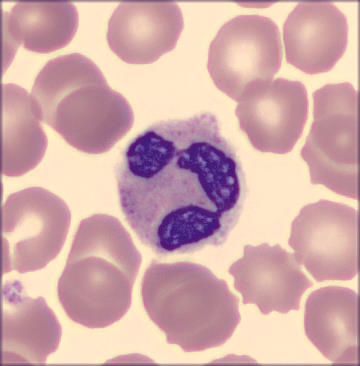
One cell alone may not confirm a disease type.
Blood smear, cell morphology.
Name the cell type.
Neutrophil.